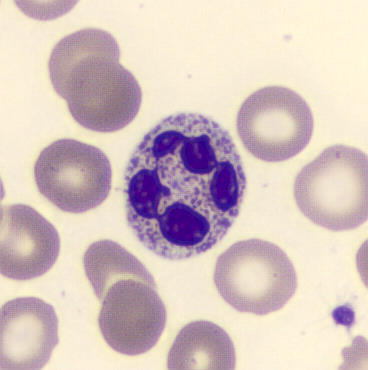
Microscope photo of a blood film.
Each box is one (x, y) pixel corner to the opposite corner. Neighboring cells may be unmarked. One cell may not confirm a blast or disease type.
Neutrophil: (122, 107) to (249, 261)